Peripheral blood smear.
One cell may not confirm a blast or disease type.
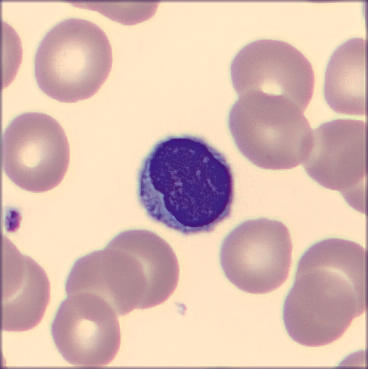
Classified as a lymphocyte.